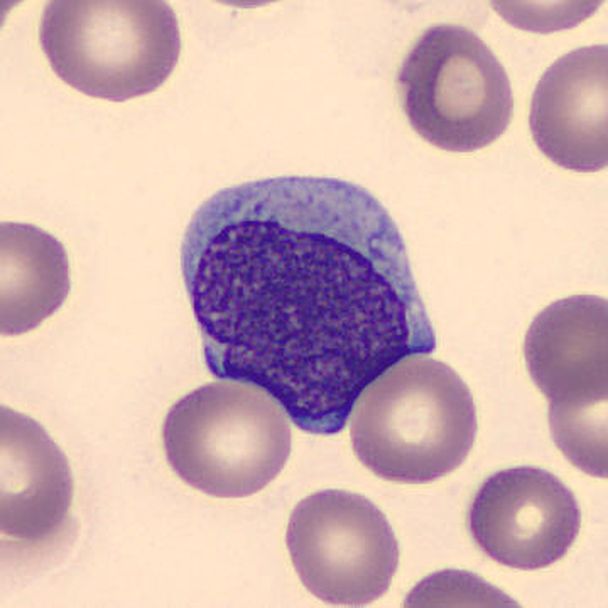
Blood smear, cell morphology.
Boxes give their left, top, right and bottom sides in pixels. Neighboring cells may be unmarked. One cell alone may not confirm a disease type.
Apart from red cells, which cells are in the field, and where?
Myeloblast: left=179, top=176, right=436, bottom=436